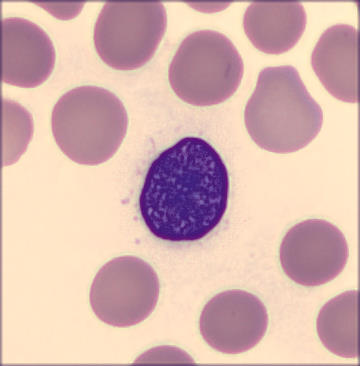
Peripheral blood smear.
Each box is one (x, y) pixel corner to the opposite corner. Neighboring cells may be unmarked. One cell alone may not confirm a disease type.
Lysed cell: (137, 134) to (231, 247)